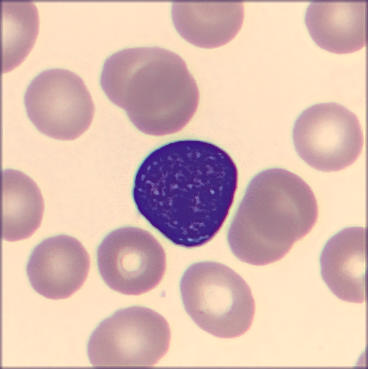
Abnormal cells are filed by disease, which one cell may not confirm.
Microscope photo of a blood film.
The cell is a lymphoblast.